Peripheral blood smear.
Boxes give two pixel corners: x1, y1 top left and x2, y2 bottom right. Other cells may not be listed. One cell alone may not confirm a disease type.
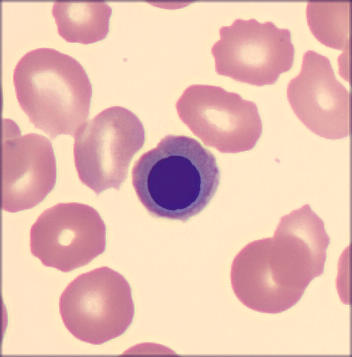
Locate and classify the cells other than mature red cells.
Erythroblast: x1=132 y1=133 x2=220 y2=221